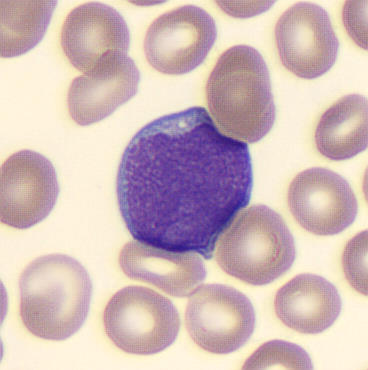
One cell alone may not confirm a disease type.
Microscope photo of a blood film.
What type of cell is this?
The cell is a myeloblast.